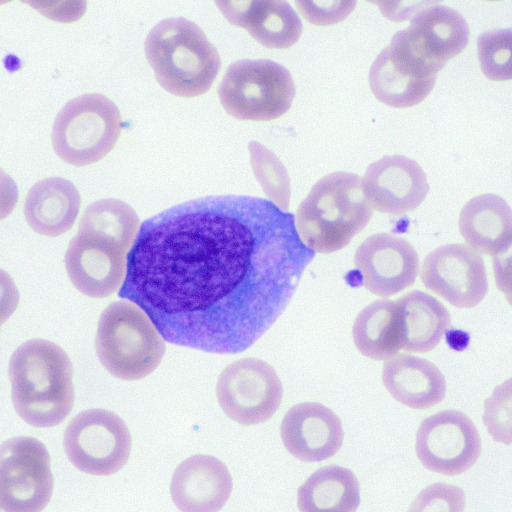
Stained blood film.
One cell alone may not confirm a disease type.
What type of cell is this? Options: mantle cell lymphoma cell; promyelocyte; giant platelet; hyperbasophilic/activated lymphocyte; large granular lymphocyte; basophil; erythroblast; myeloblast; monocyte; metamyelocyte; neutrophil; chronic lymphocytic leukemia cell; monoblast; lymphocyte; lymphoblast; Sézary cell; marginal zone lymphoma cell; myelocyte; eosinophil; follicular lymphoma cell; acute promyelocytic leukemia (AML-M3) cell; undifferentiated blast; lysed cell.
Promyelocyte.